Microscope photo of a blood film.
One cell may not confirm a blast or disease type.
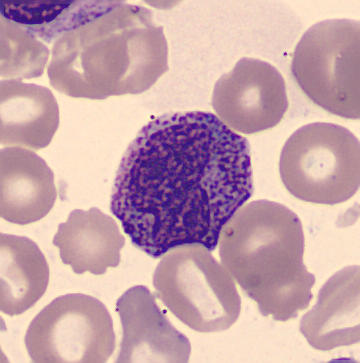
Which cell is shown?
Metamyelocyte.